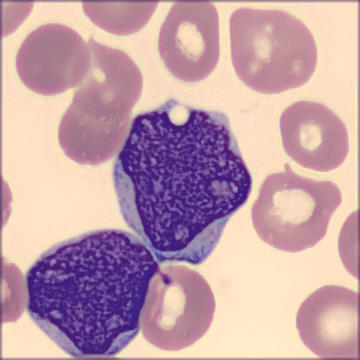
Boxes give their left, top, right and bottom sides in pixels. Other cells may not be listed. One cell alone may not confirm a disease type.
Stained blood film.
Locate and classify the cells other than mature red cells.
Undifferentiated blast: left=25, top=227, right=158, bottom=356
Undifferentiated blast: left=112, top=99, right=252, bottom=264